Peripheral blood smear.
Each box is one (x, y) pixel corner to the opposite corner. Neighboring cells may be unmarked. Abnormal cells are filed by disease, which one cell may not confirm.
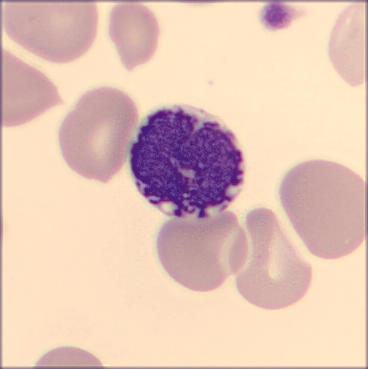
Basophil: (128, 102) to (244, 218)